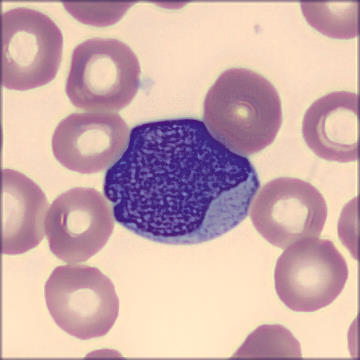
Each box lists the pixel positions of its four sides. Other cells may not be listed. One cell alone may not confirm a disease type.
Blood smear, cell morphology.
left=102, top=115, right=261, bottom=249: myeloblast